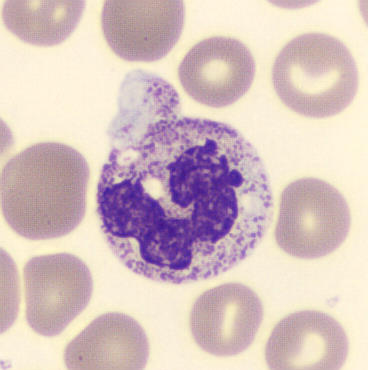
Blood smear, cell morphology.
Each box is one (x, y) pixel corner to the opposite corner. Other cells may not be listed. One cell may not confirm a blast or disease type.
Neutrophil: (93, 112) to (273, 287)